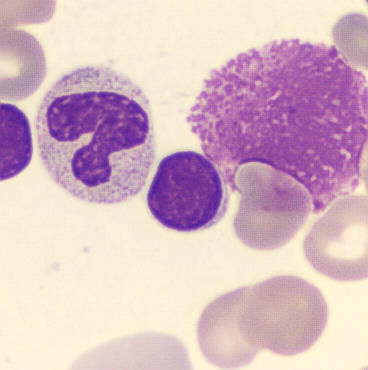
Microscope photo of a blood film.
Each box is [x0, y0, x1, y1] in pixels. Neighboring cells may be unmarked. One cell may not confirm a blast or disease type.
[27, 42, 150, 204]: neutrophil
[146, 149, 226, 232]: follicular lymphoma cell